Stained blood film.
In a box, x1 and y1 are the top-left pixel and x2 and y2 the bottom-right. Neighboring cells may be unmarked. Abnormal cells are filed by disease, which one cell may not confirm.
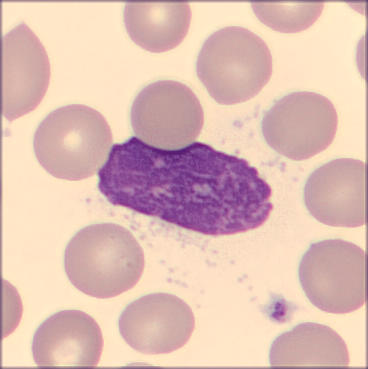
x1=94 y1=134 x2=274 y2=240: lysed cell